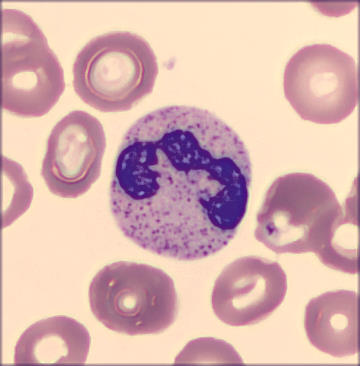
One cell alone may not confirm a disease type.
Peripheral blood smear.
This is a neutrophil.